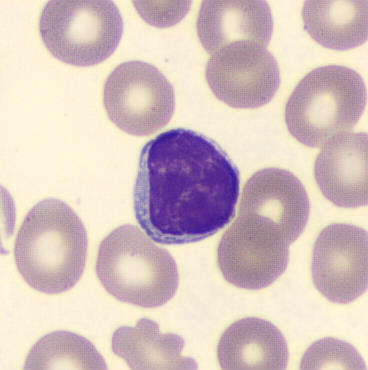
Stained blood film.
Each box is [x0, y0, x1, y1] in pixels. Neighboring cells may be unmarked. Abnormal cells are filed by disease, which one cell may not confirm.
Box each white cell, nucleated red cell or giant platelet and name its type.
Chronic lymphocytic leukemia cell: [130, 125, 242, 247]